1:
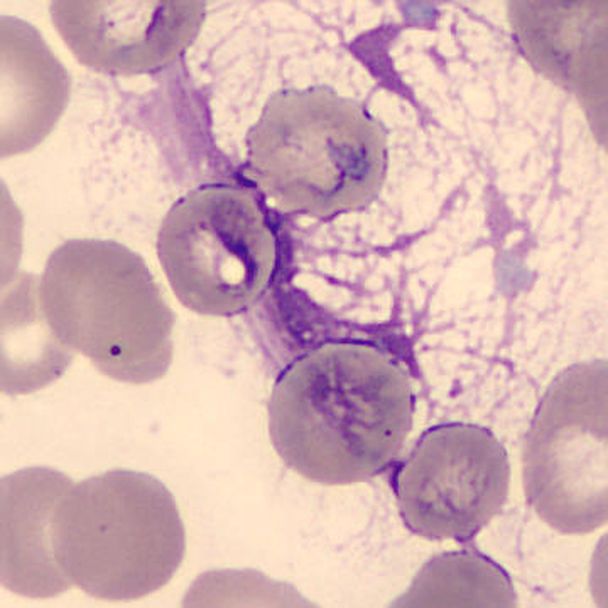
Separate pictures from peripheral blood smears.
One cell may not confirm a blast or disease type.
Lysed cell.
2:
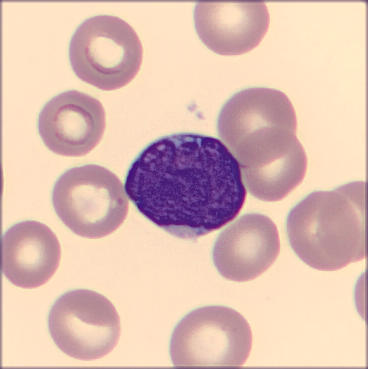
Lymphoblast.
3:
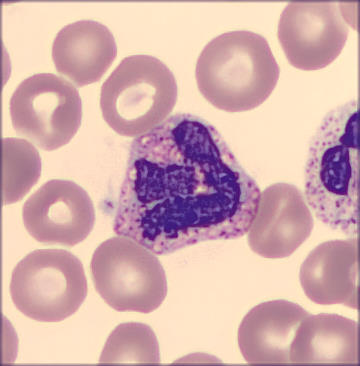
Basophil.
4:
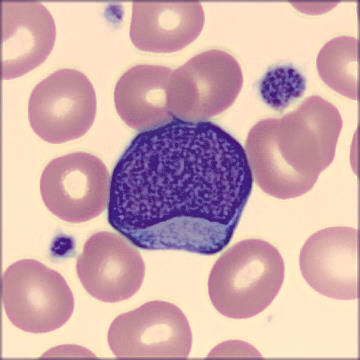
Myeloblast.
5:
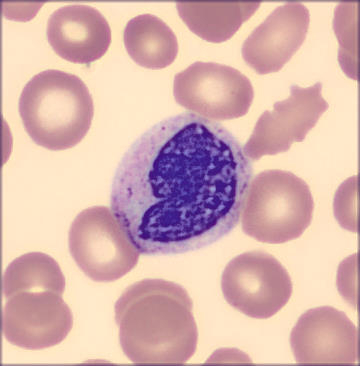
Metamyelocyte.
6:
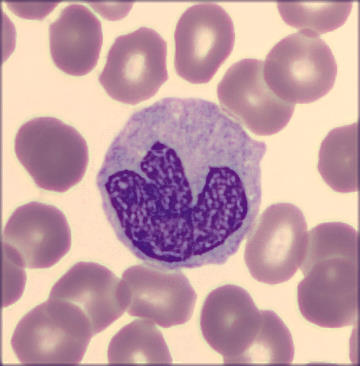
Monocyte.